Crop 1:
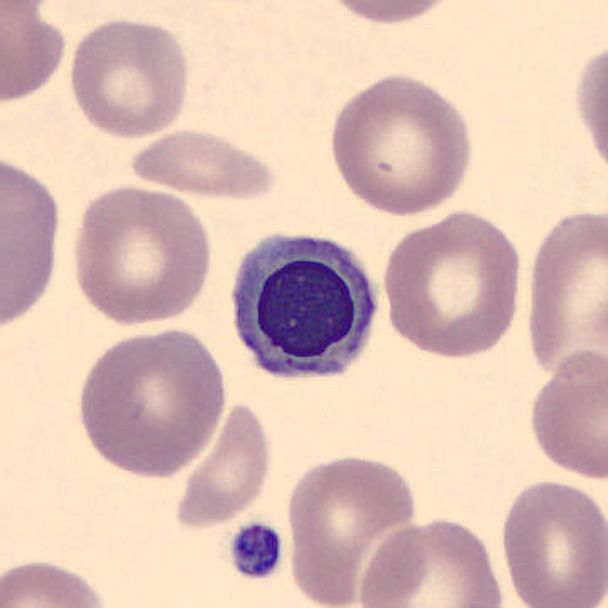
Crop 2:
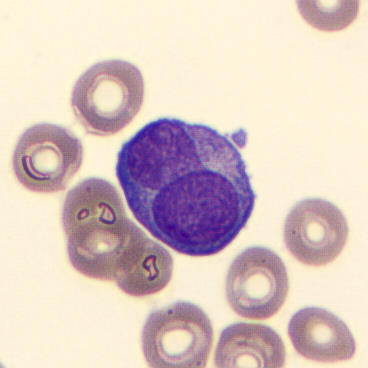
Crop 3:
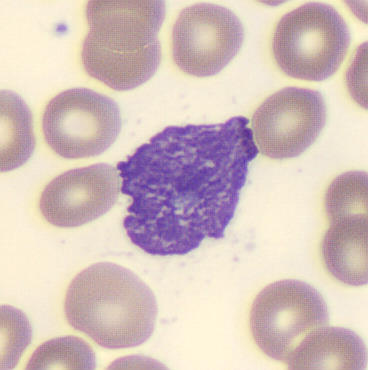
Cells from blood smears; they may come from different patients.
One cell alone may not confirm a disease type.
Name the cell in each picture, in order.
Crop 1: erythroblast
Crop 2: acute promyelocytic leukemia (AML-M3) cell
Crop 3: lysed cell